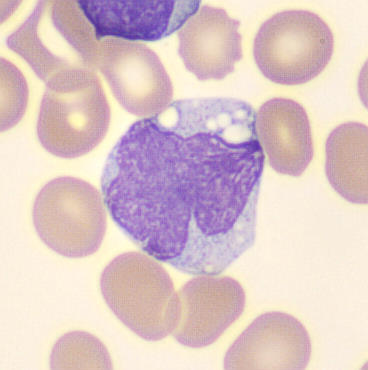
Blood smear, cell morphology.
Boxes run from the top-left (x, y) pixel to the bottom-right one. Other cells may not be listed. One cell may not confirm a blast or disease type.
(95, 95) to (270, 281): monocyte